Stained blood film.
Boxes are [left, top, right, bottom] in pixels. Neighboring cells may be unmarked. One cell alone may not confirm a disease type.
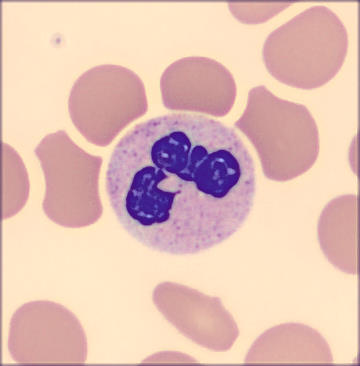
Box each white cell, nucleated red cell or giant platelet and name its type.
Neutrophil: [104, 111, 257, 258]